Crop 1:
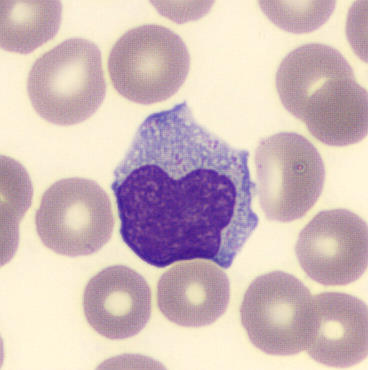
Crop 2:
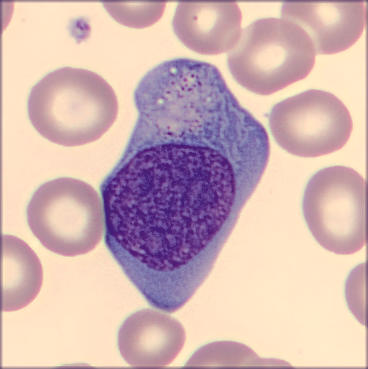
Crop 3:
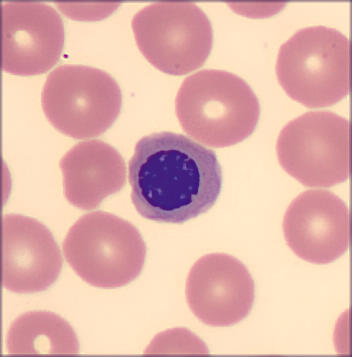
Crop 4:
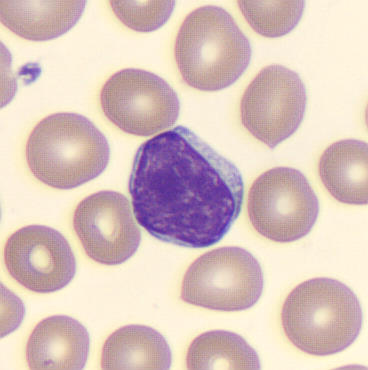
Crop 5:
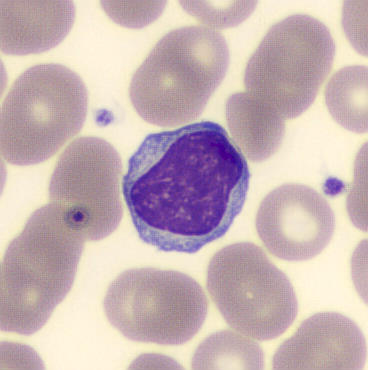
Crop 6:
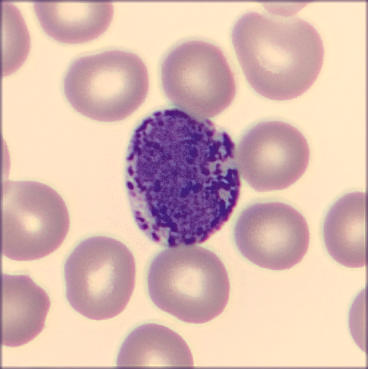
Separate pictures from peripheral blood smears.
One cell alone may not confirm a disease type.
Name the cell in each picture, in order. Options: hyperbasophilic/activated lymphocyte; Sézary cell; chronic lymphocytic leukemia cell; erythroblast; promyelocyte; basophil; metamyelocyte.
Crop 1: hyperbasophilic/activated lymphocyte
Crop 2: hyperbasophilic/activated lymphocyte
Crop 3: erythroblast
Crop 4: chronic lymphocytic leukemia cell
Crop 5: hyperbasophilic/activated lymphocyte
Crop 6: basophil